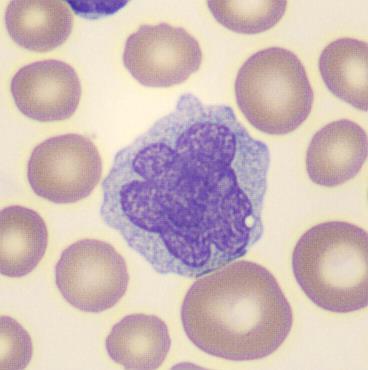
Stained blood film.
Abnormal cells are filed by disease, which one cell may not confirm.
Monocyte.